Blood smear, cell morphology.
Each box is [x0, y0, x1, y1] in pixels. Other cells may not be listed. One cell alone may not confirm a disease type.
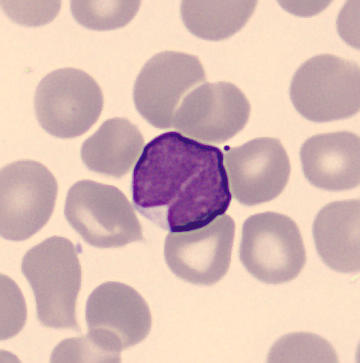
Follicular lymphoma cell: [129, 131, 233, 240]